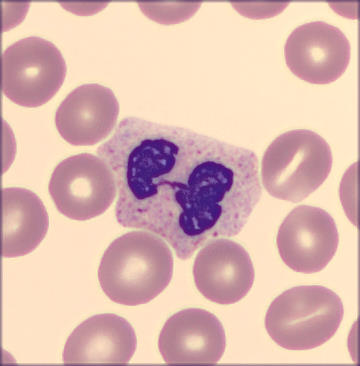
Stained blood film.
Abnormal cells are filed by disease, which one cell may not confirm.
The cell is a neutrophil.